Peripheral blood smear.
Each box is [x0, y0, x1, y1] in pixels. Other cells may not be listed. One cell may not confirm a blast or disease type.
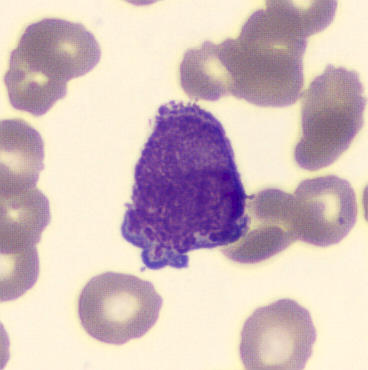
Acute promyelocytic leukemia (AML-M3) cell: [118, 101, 250, 270]